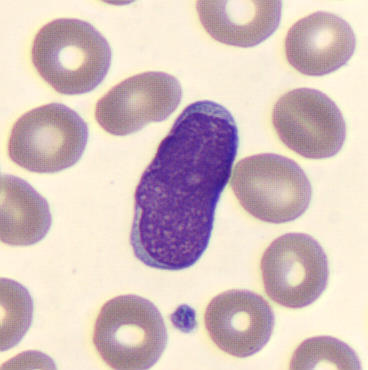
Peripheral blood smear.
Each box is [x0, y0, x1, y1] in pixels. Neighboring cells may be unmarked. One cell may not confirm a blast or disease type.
[127, 99, 244, 273]: undifferentiated blast